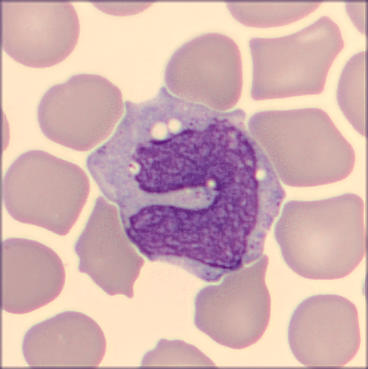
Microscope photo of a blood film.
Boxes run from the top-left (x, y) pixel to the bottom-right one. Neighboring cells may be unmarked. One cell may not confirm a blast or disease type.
(84, 89) to (284, 284): monocyte